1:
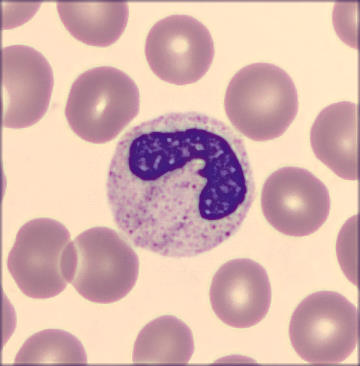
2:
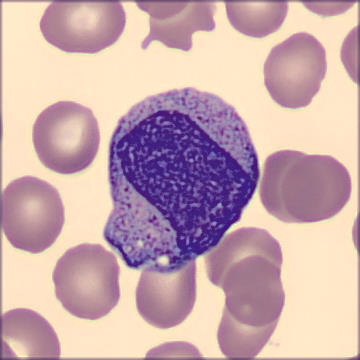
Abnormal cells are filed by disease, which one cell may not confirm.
Separate pictures from peripheral blood smears.
1: neutrophil
2: acute promyelocytic leukemia (AML-M3) cell